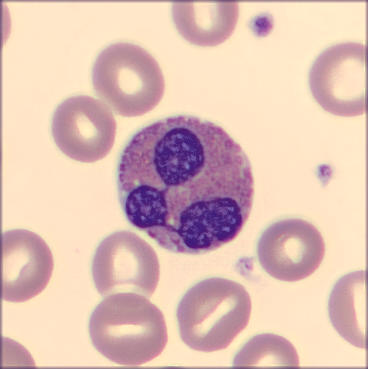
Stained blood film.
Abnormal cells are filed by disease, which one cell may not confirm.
Cell type: eosinophil.